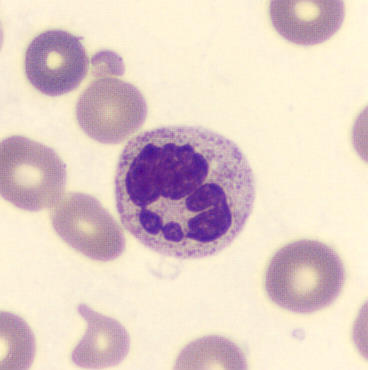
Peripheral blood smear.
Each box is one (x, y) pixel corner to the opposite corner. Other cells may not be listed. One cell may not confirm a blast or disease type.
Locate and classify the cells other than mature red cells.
Neutrophil: (112, 122) to (257, 262)